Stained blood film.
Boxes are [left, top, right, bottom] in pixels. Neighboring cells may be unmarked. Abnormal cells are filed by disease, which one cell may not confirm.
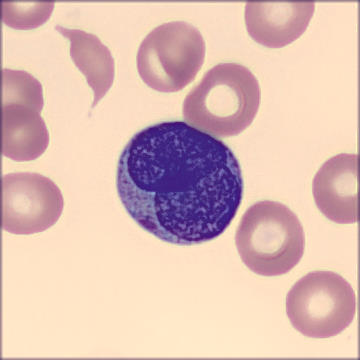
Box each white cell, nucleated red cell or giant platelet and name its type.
Acute promyelocytic leukemia (AML-M3) cell: [113, 118, 246, 247]